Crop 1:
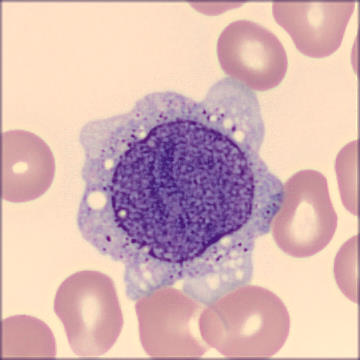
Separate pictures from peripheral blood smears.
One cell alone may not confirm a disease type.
Monoblast.
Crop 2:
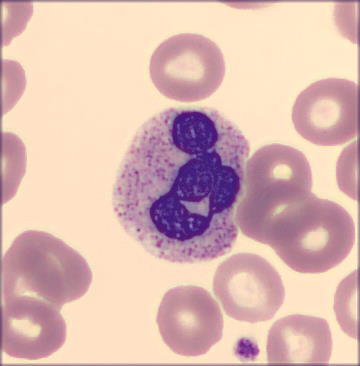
Neutrophil.
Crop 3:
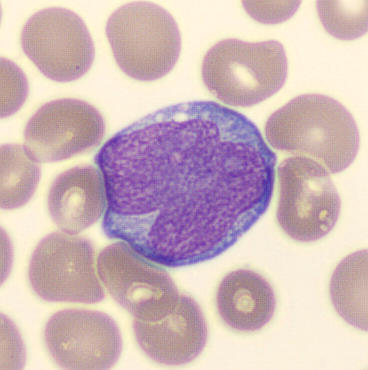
Monoblast.
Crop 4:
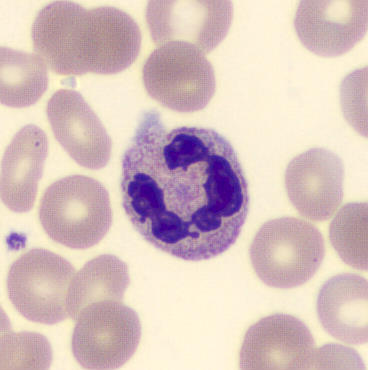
Neutrophil.
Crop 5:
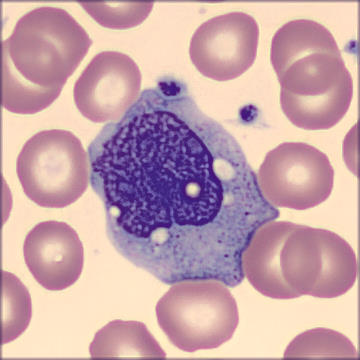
Monocyte.
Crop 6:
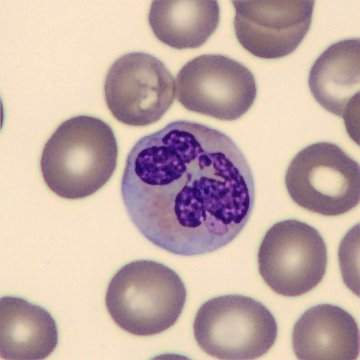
Neutrophil.